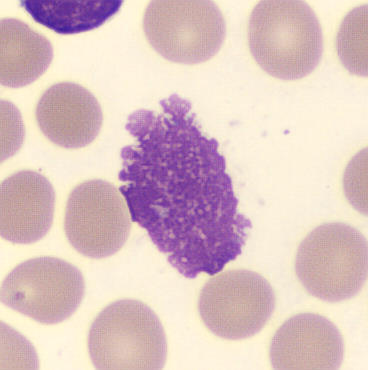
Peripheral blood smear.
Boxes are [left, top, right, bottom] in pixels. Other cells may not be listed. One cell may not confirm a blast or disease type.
[114, 96, 252, 279]: lysed cell